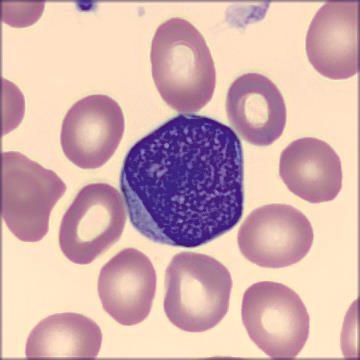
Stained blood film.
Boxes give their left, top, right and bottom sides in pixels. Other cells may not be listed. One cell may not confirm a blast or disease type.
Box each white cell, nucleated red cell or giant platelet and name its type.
Undifferentiated blast: left=120, top=112, right=247, bottom=249